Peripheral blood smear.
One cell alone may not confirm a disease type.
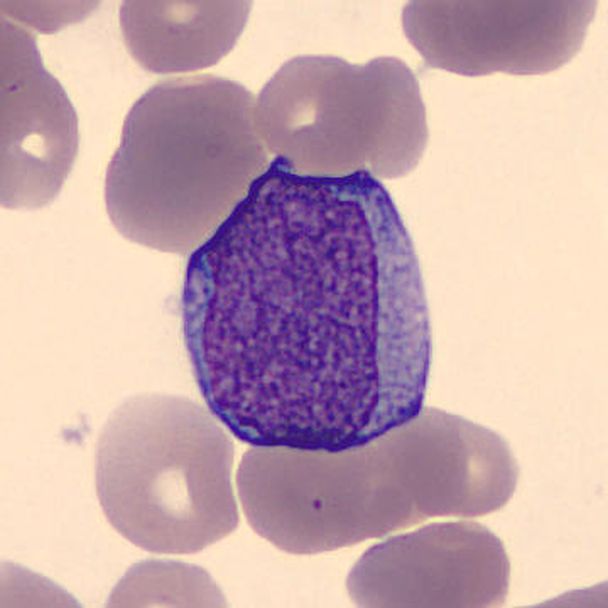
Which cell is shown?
The cell is a myeloblast.